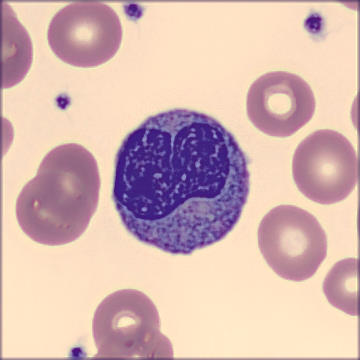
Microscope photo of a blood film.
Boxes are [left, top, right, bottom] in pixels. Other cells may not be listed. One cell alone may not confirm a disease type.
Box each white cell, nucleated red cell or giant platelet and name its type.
Monocyte: [111, 105, 253, 256]